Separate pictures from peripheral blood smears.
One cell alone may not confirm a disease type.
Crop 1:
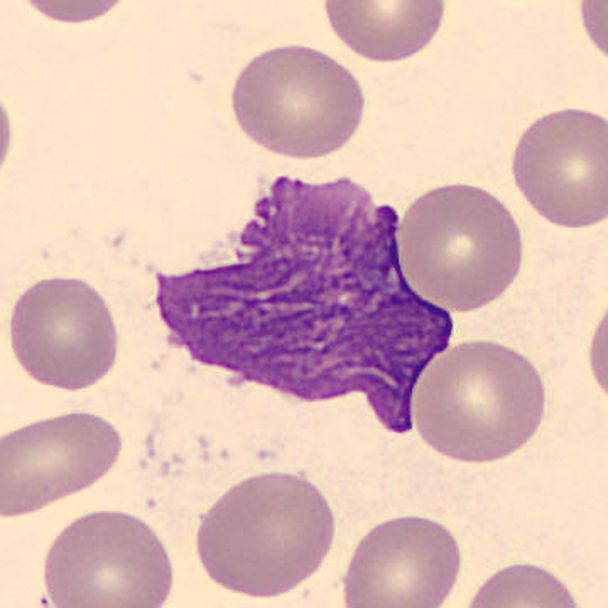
Lysed cell.
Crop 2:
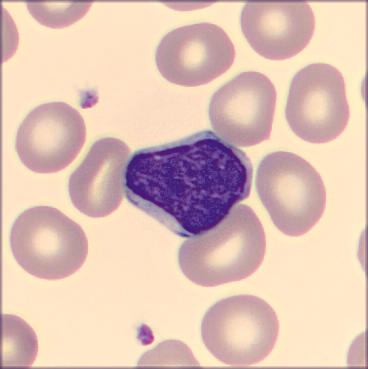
Chronic lymphocytic leukemia cell.
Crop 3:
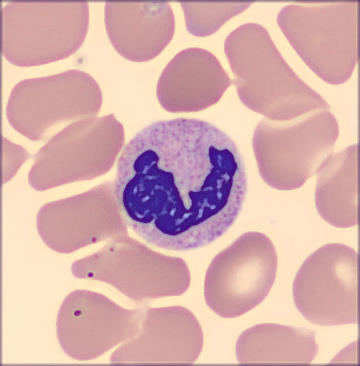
Neutrophil.